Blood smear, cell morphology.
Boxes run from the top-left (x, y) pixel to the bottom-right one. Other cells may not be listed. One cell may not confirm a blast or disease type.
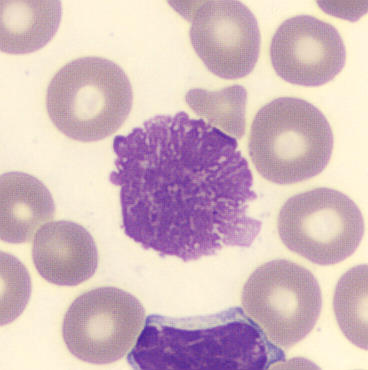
Lysed cell: (106, 109) to (258, 262)